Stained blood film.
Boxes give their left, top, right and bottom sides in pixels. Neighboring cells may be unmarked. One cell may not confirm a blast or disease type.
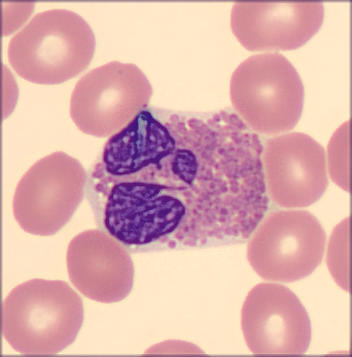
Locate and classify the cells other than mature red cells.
Eosinophil: left=87, top=101, right=270, bottom=254